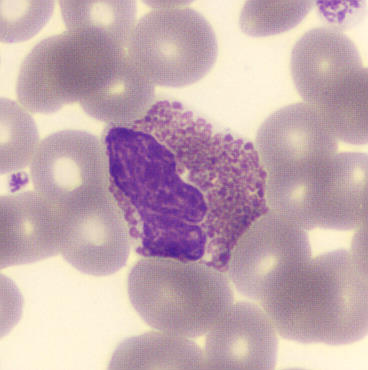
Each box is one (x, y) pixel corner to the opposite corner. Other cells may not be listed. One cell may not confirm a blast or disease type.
Microscope photo of a blood film.
(102, 98) to (268, 265): eosinophil